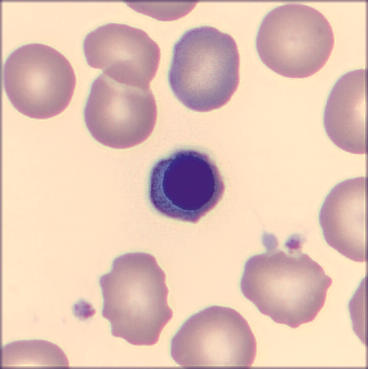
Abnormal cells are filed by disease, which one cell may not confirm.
Microscope photo of a blood film.
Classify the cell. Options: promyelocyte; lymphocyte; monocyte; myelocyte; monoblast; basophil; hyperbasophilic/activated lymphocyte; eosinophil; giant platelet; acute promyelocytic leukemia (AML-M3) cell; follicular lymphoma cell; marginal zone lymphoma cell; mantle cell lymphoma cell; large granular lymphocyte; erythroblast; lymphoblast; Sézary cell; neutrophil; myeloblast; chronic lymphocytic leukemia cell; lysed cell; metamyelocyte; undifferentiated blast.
Erythroblast.